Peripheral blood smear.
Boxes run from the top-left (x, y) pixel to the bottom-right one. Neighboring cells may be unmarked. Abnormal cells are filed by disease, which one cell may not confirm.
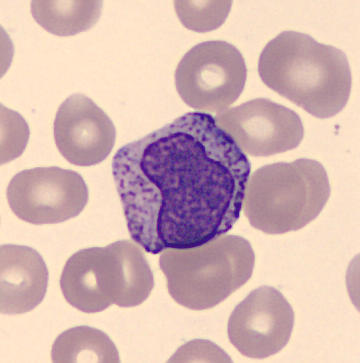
Myelocyte: (110, 111) to (251, 257)